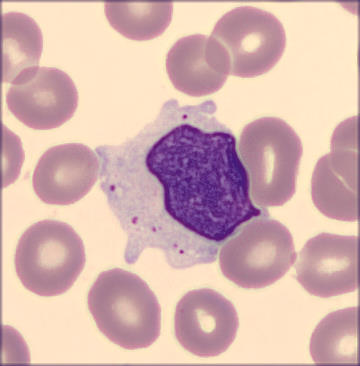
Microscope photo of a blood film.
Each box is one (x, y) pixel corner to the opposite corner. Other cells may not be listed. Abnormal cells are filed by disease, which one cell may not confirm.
(100, 100) to (257, 270): large granular lymphocyte